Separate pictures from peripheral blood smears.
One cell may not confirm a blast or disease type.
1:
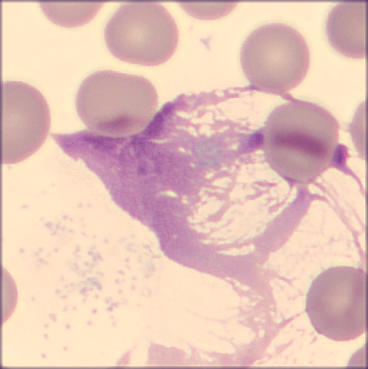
Lysed cell.
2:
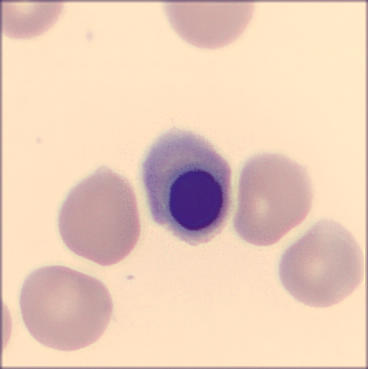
Erythroblast.
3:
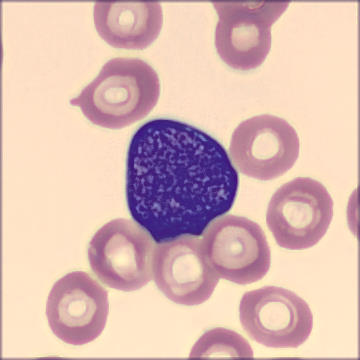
Undifferentiated blast.